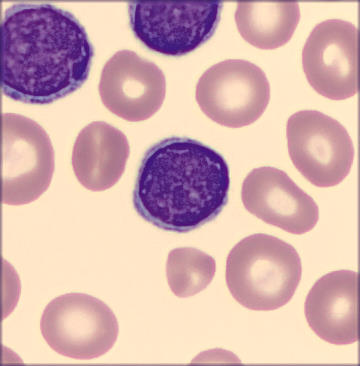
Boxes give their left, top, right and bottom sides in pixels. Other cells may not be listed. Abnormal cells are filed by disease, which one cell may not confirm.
Stained blood film.
left=0, top=0, right=94, bottom=106: chronic lymphocytic leukemia cell
left=131, top=134, right=231, bottom=235: chronic lymphocytic leukemia cell